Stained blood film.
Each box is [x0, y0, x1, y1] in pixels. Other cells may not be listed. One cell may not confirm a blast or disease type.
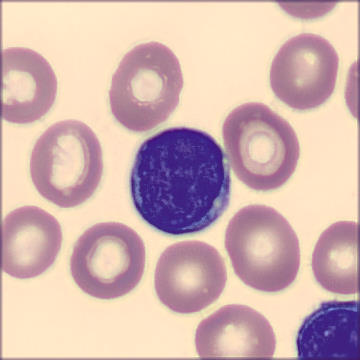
Lymphocyte: [127, 126, 233, 238]